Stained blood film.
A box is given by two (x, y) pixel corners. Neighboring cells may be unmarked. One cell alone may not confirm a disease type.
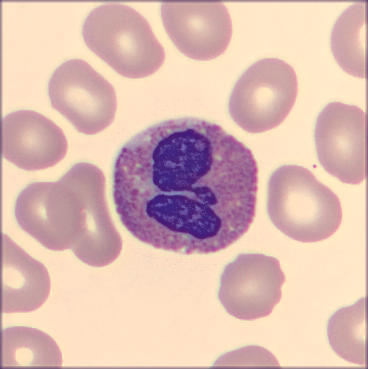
(109, 115)-(260, 258): eosinophil